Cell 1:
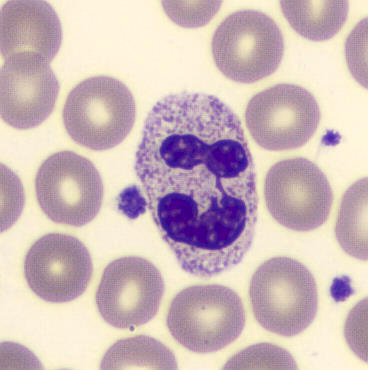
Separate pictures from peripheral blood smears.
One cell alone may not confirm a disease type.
Neutrophil.
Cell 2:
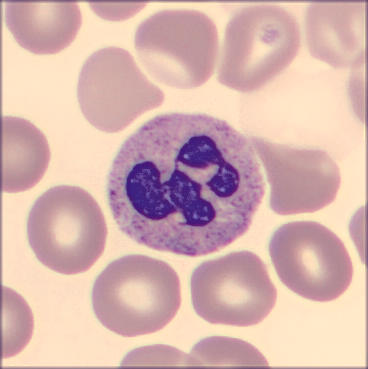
Neutrophil.
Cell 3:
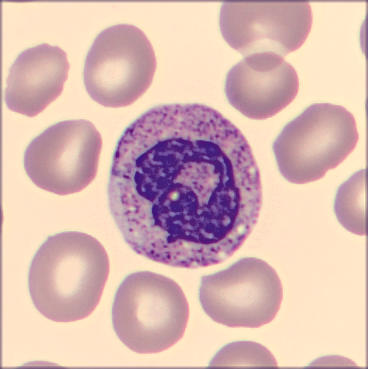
Neutrophil.
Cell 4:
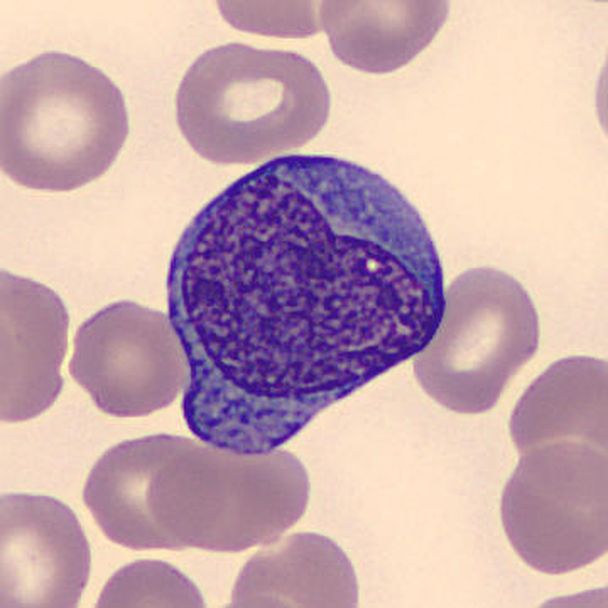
Monoblast.
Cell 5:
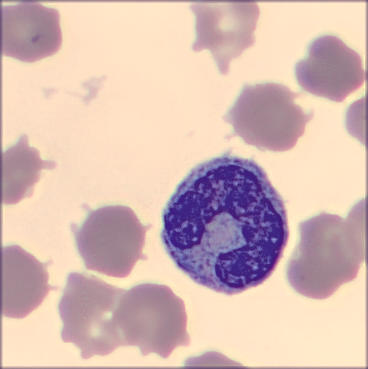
Monocyte.
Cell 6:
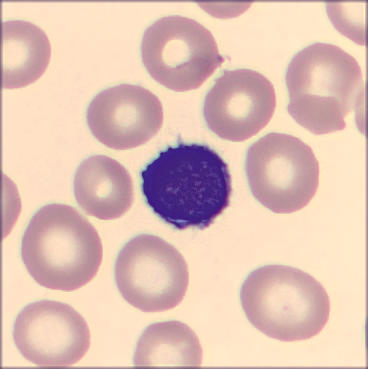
Chronic lymphocytic leukemia cell.